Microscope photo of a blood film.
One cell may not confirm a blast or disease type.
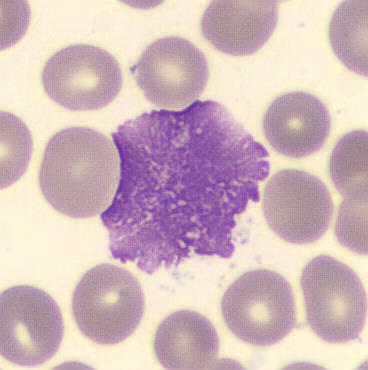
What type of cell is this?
The cell is a lysed cell.